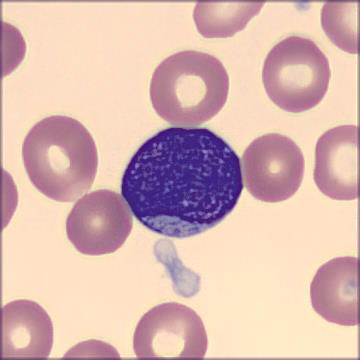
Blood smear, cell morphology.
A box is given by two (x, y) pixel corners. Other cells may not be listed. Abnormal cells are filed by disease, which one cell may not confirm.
(120, 124)-(244, 240): myeloblast